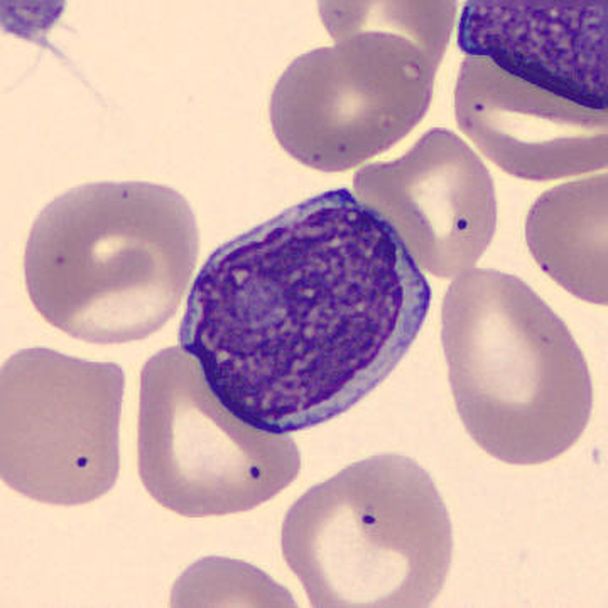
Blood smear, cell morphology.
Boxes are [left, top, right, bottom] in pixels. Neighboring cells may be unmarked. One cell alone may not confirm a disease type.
Myeloblast: [178, 188, 433, 434]